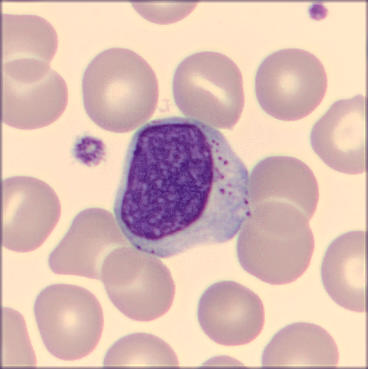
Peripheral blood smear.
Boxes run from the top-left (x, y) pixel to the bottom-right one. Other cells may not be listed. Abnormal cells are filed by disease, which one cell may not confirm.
Large granular lymphocyte: (112, 116) to (248, 259)